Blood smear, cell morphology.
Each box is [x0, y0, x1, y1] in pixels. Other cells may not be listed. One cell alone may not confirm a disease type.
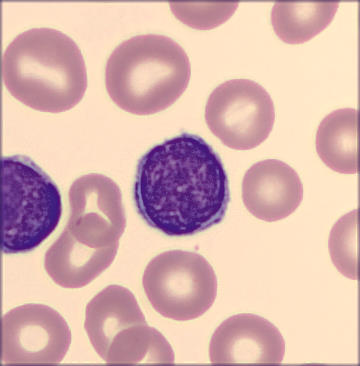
Chronic lymphocytic leukemia cell: [0, 153, 63, 255]
Chronic lymphocytic leukemia cell: [131, 132, 230, 238]